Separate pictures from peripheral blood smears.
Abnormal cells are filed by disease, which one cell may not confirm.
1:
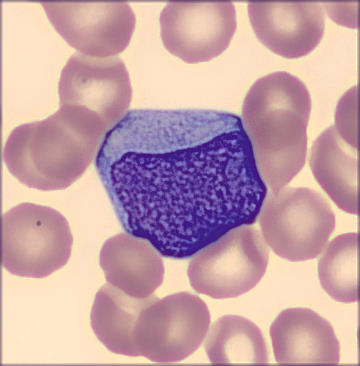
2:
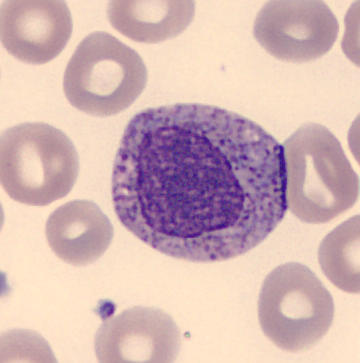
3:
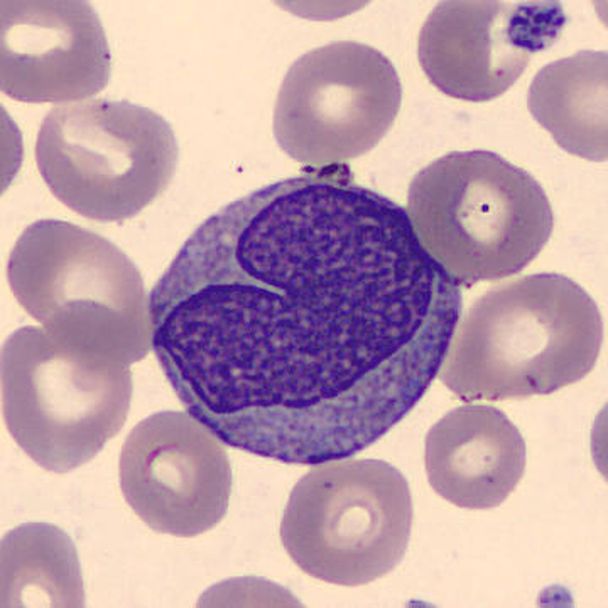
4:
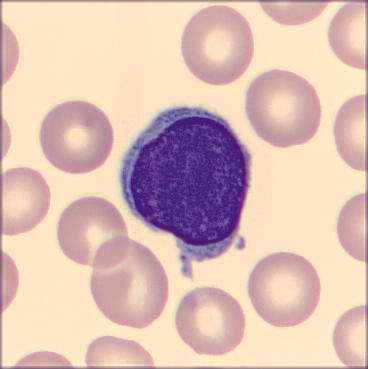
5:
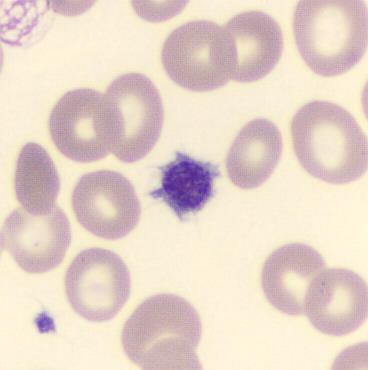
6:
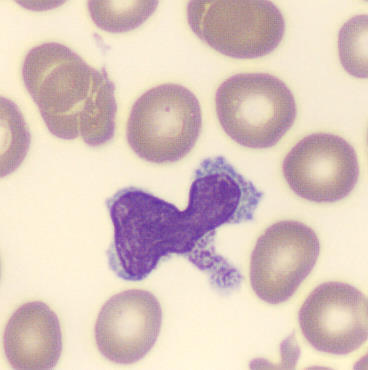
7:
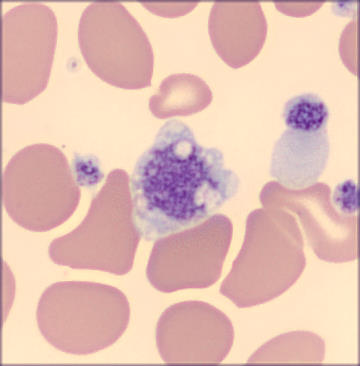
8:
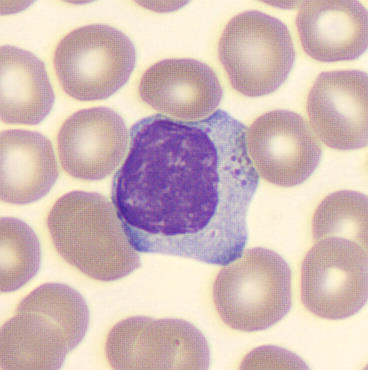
1: myeloblast
2: myelocyte
3: monocyte
4: Sézary cell
5: giant platelet
6: large granular lymphocyte
7: giant platelet
8: large granular lymphocyte